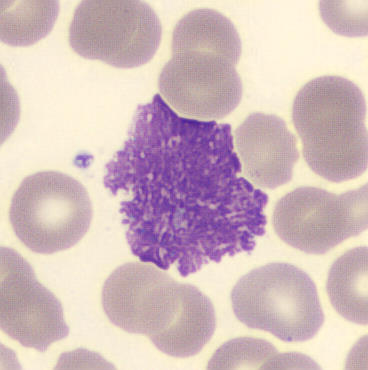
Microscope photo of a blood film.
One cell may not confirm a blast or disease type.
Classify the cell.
This is a lysed cell.